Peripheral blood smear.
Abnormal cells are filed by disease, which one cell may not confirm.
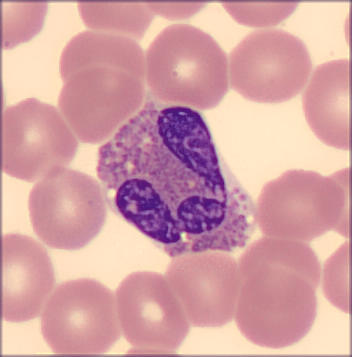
Eosinophil.